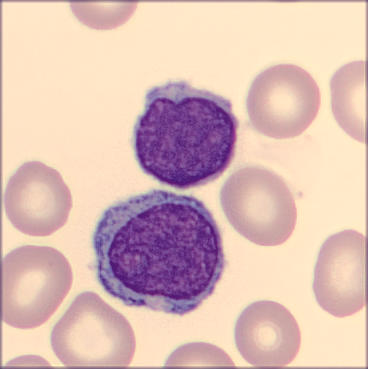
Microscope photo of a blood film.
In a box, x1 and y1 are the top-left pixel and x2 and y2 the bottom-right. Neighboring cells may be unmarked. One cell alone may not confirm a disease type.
x1=89 y1=187 x2=225 y2=316: marginal zone lymphoma cell
x1=131 y1=79 x2=238 y2=189: marginal zone lymphoma cell